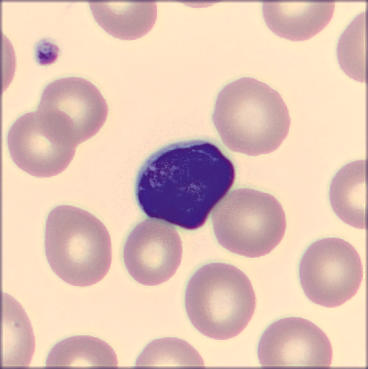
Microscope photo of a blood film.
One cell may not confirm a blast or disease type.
Cell type: chronic lymphocytic leukemia cell.